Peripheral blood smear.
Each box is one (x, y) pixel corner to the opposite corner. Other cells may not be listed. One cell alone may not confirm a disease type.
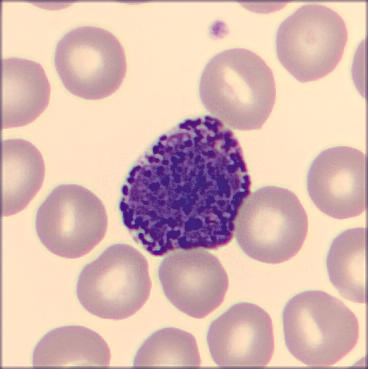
Basophil: (117, 115) to (253, 259)